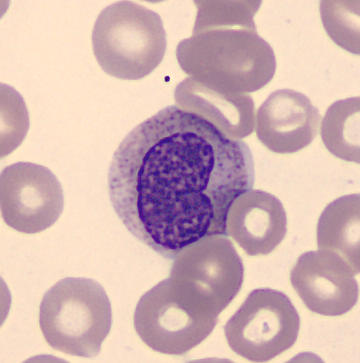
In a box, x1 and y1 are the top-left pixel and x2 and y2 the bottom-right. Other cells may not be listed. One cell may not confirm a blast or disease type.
Blood smear, cell morphology.
Metamyelocyte: x1=105 y1=102 x2=251 y2=259